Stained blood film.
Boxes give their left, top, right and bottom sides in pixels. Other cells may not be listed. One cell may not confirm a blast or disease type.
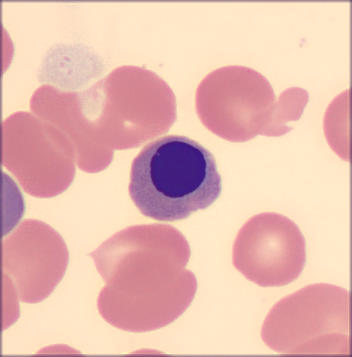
Erythroblast: left=128, top=133, right=222, bottom=222